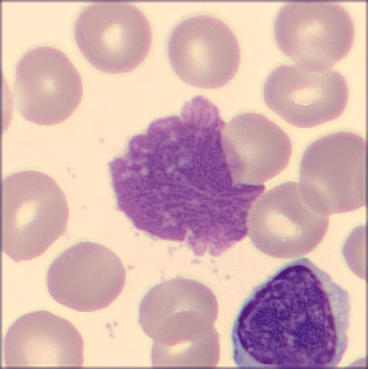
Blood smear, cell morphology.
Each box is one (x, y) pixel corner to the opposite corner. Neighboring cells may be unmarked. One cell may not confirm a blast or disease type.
Lysed cell: (107, 98) to (257, 258)
Marginal zone lymphoma cell: (197, 259) to (335, 369)